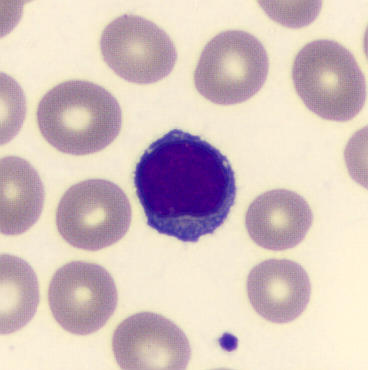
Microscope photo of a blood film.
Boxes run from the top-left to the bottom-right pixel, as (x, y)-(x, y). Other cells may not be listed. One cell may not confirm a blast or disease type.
Lymphocyte: (132, 125)-(239, 243)